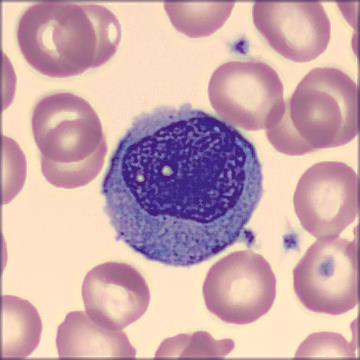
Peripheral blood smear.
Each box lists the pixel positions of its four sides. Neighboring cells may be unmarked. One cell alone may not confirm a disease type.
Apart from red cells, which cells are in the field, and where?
Monocyte: left=99, top=102, right=264, bottom=268